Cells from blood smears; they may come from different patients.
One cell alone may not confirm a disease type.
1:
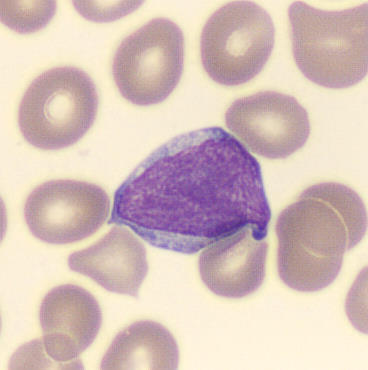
Undifferentiated blast.
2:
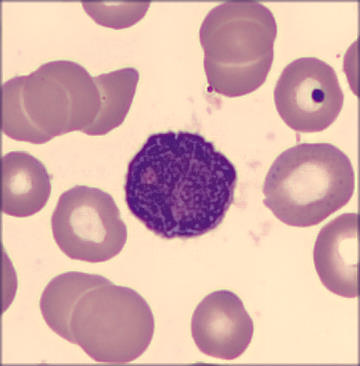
Mantle cell lymphoma cell.